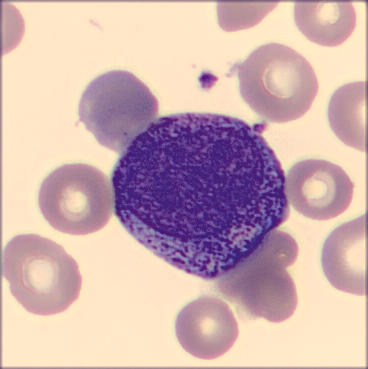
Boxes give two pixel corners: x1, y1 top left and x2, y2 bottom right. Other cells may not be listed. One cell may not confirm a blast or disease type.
Peripheral blood smear.
Promyelocyte: x1=109 y1=108 x2=289 y2=280